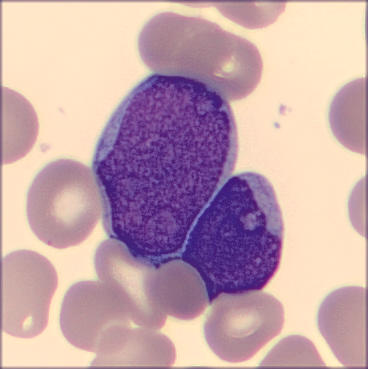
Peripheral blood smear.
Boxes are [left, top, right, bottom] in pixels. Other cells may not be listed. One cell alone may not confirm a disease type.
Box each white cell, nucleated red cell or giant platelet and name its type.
Myeloblast: [96, 71, 276, 314]
Undifferentiated blast: [184, 174, 303, 302]